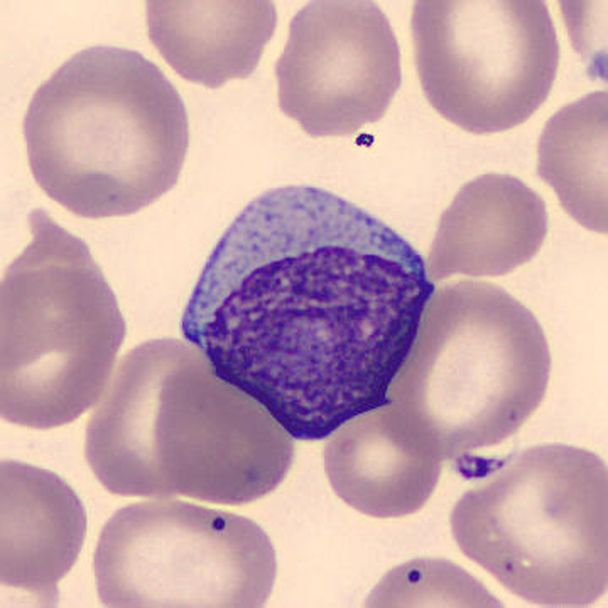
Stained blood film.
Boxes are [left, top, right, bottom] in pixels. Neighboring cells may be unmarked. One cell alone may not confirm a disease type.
[179, 185, 433, 439]: myeloblast